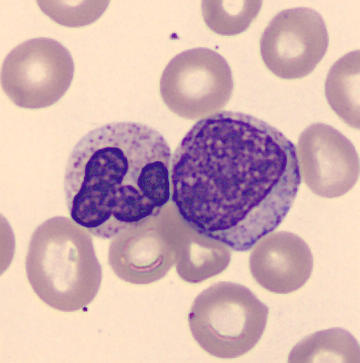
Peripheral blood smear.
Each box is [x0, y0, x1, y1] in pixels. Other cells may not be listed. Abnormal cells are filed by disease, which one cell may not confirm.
Myelocyte: [169, 108, 301, 251]